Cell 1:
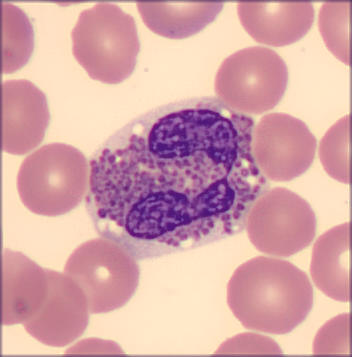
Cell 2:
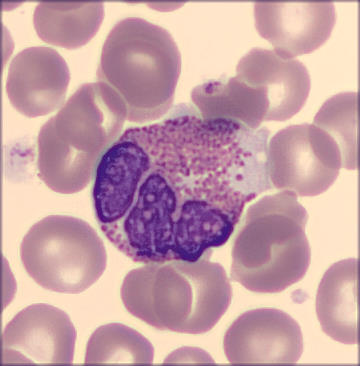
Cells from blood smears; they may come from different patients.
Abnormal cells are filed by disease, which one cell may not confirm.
Cell 1: eosinophil
Cell 2: eosinophil